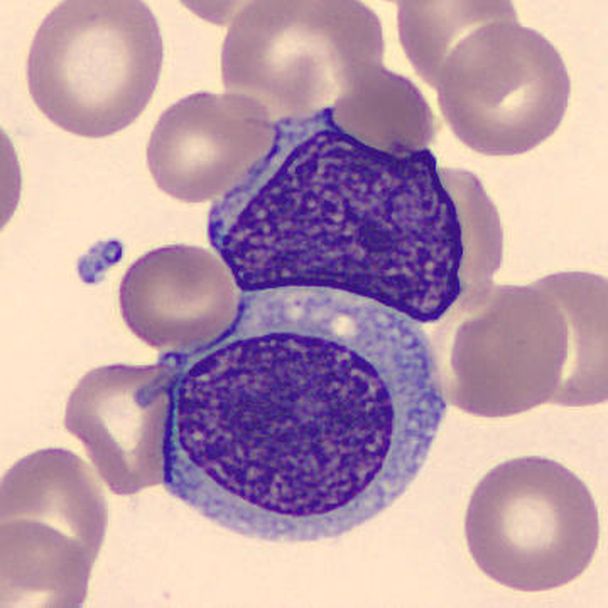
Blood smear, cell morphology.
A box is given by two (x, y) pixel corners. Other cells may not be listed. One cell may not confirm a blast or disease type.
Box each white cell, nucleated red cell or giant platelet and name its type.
Monoblast: (153, 286)-(447, 546)
Undifferentiated blast: (205, 80)-(497, 300)